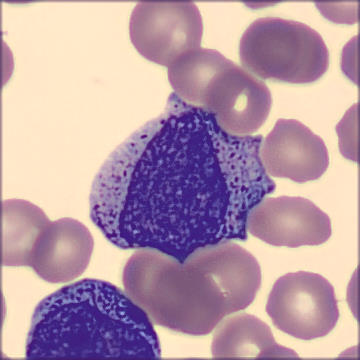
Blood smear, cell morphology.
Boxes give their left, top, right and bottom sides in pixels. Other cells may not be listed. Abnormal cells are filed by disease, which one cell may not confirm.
left=87, top=94, right=269, bottom=264: acute promyelocytic leukemia (AML-M3) cell